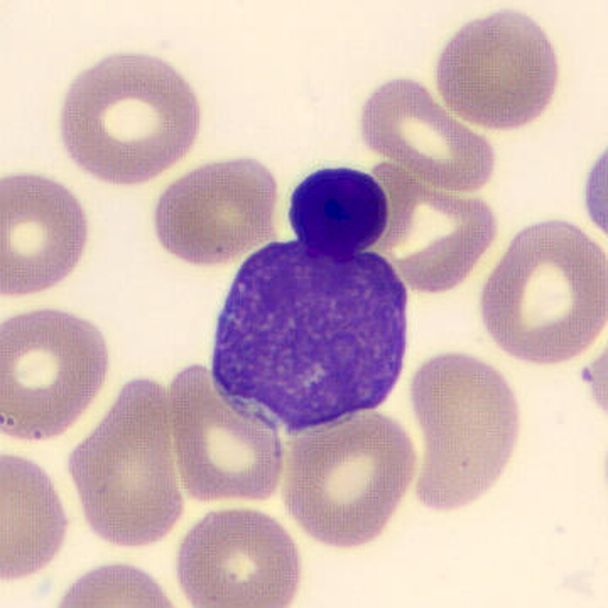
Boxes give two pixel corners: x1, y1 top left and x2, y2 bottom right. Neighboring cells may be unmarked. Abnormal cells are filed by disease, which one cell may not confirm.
Stained blood film.
x1=208 y1=238 x2=411 y2=435: undifferentiated blast